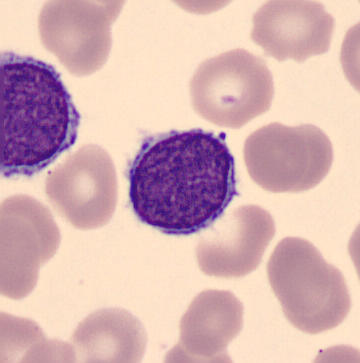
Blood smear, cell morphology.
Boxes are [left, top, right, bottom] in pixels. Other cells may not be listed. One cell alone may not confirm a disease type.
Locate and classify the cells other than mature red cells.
Marginal zone lymphoma cell: [0, 50, 80, 179]
Marginal zone lymphoma cell: [125, 126, 237, 235]